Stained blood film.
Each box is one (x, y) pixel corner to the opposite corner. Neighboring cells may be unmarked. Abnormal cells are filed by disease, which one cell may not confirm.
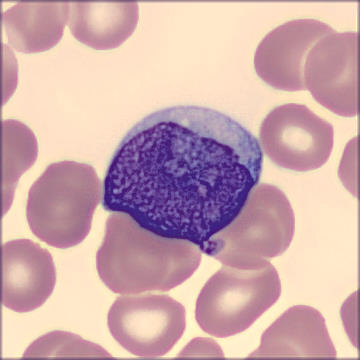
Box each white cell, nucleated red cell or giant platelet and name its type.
Myeloblast: (101, 101) to (261, 252)